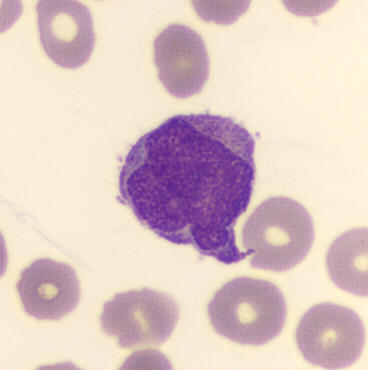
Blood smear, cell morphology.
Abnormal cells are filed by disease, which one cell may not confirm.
Cell type: acute promyelocytic leukemia (AML-M3) cell.